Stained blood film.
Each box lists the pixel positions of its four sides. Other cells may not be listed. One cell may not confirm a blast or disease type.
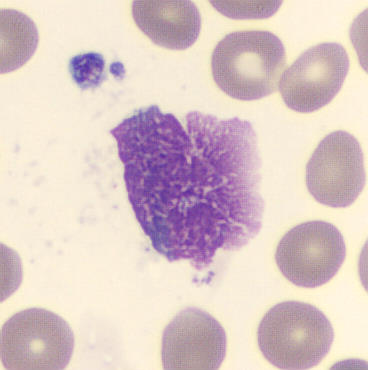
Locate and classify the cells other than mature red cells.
Lysed cell: left=113, top=102, right=264, bottom=286